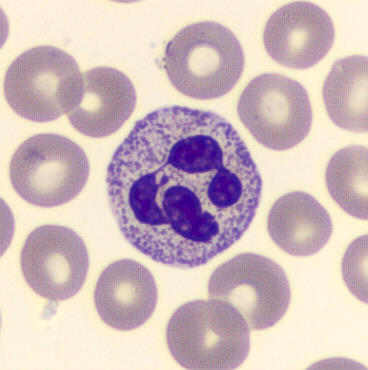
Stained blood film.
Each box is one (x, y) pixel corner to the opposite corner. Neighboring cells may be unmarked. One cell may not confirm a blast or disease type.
Neutrophil: (103, 103) to (264, 270)